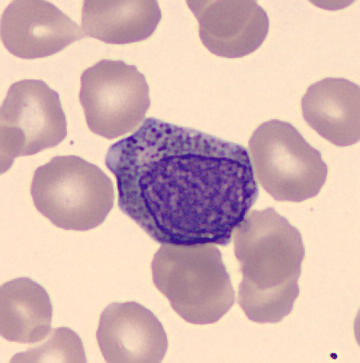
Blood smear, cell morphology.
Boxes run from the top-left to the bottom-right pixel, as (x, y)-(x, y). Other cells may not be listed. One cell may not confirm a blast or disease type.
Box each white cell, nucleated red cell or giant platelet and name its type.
Myelocyte: (104, 116)-(258, 249)